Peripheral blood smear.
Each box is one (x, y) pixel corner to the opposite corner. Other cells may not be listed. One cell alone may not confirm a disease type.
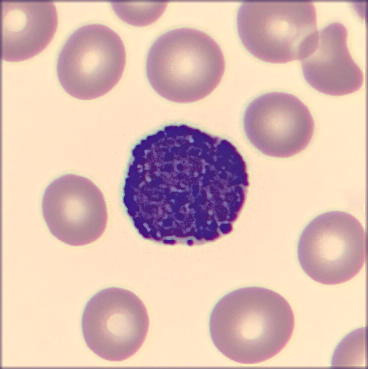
(120, 120) to (250, 246): basophil